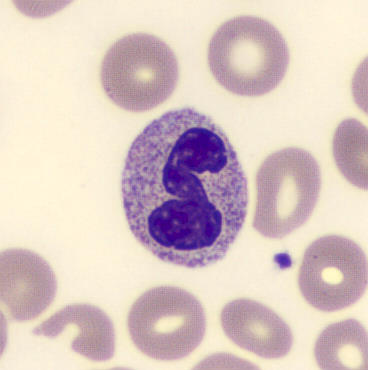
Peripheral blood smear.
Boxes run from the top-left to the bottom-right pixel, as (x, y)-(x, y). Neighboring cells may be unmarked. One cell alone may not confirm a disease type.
Neutrophil: (116, 106)-(251, 269)